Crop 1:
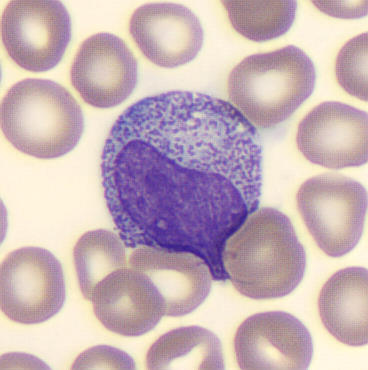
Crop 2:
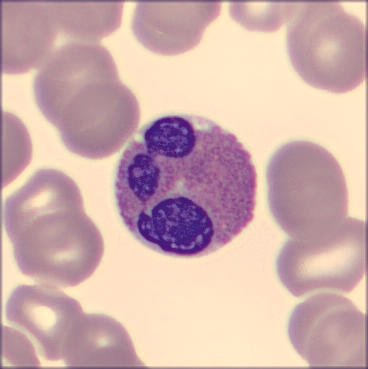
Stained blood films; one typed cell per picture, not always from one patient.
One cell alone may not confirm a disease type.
Crop 1: promyelocyte
Crop 2: eosinophil